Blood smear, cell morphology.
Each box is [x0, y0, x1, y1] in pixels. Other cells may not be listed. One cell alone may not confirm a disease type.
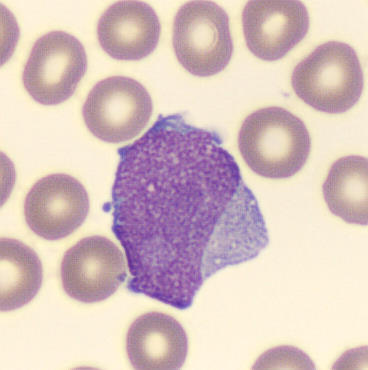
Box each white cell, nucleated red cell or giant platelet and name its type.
Undifferentiated blast: [105, 109, 269, 310]